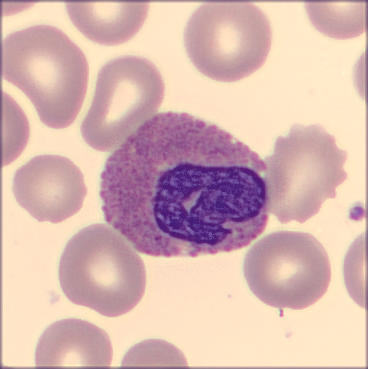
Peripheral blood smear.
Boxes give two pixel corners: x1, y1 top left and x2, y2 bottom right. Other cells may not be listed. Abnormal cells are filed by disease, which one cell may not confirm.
x1=98 y1=111 x2=267 y2=261: eosinophil